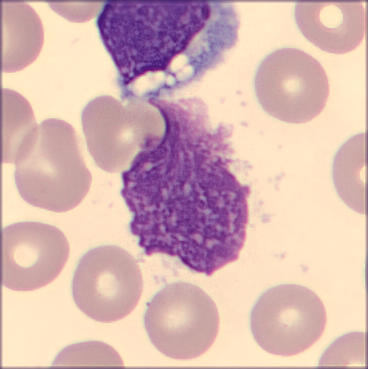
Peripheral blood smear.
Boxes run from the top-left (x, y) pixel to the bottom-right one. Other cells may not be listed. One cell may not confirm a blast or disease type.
Marginal zone lymphoma cell: (105, 0) to (204, 87)
Lysed cell: (120, 105) to (252, 276)